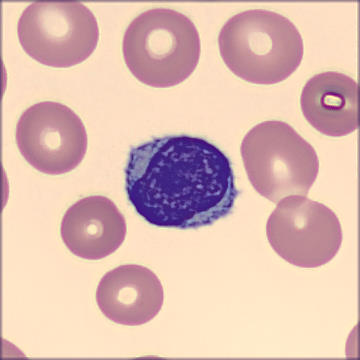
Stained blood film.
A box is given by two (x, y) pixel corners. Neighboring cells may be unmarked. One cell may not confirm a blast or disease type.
Chronic lymphocytic leukemia cell: (124, 132)-(238, 231)